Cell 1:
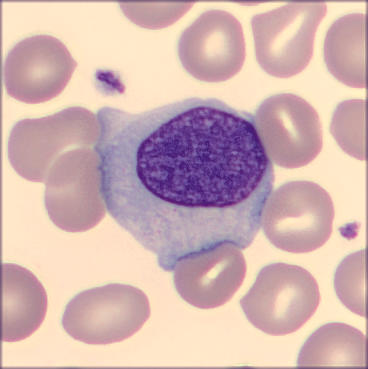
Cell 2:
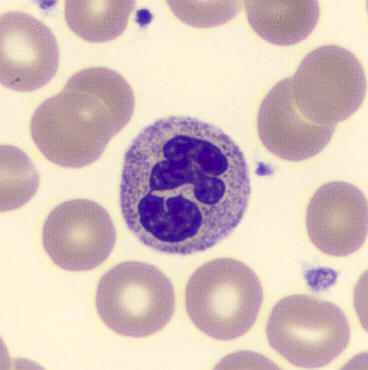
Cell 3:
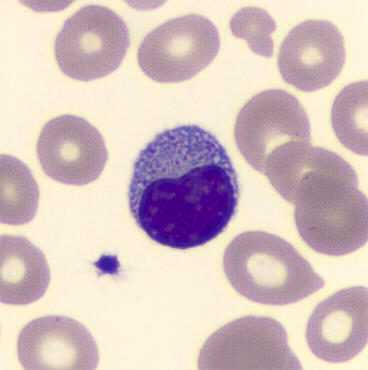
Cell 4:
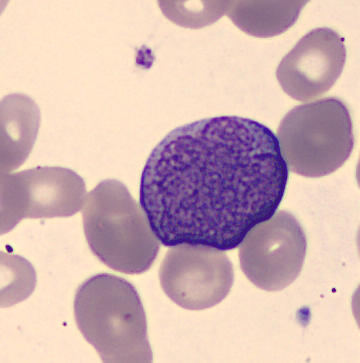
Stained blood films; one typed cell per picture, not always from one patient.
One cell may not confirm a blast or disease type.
Cell 1: hyperbasophilic/activated lymphocyte
Cell 2: neutrophil
Cell 3: lymphocyte
Cell 4: acute promyelocytic leukemia (AML-M3) cell